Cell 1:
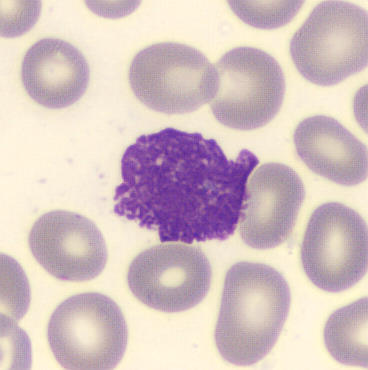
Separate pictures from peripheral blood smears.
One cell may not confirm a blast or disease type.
Lysed cell.
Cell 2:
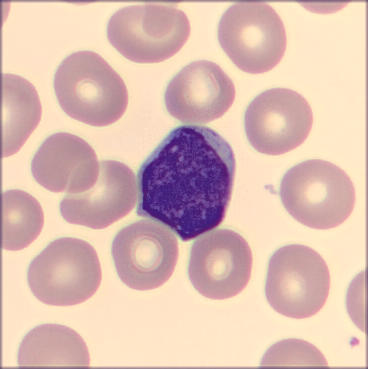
Chronic lymphocytic leukemia cell.
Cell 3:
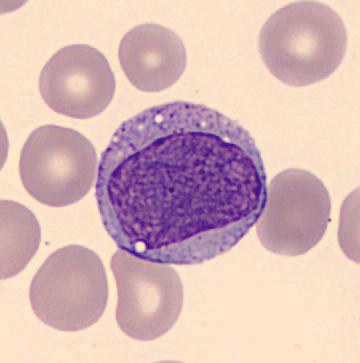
Monoblast.
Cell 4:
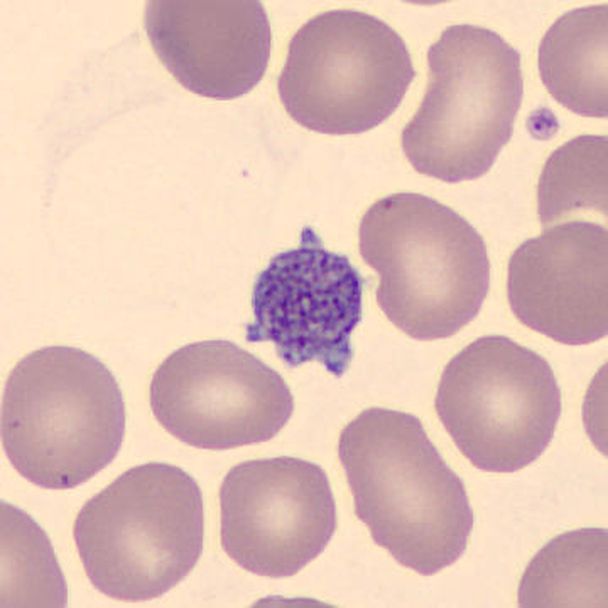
Giant platelet.